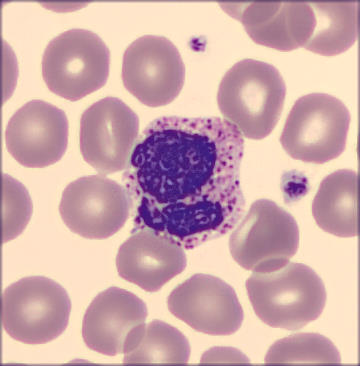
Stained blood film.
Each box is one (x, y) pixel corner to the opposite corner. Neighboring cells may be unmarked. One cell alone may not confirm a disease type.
Basophil: (124, 113) to (245, 249)